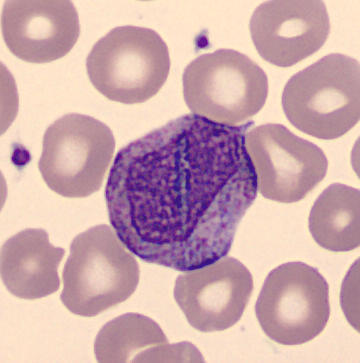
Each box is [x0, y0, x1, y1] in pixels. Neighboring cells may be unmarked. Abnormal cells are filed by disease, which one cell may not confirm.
Microscope photo of a blood film.
Myelocyte: [102, 113, 259, 273]